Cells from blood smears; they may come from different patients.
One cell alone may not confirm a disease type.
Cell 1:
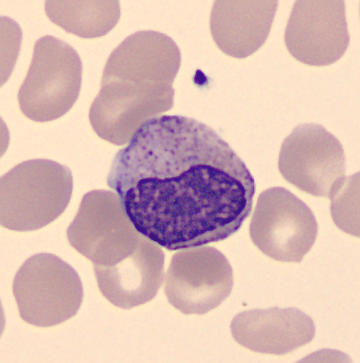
Metamyelocyte.
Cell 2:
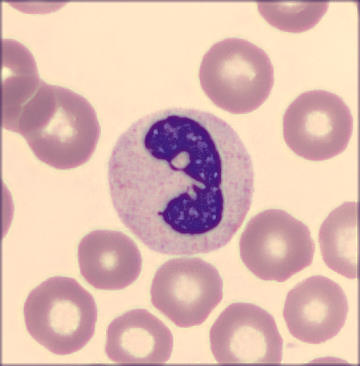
Neutrophil.
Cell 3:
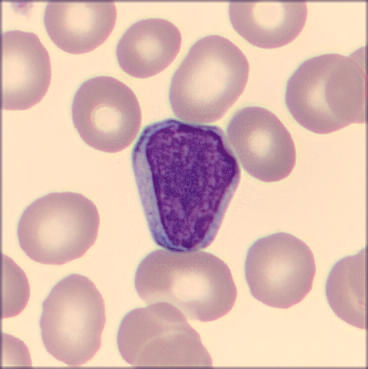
Lymphocyte.